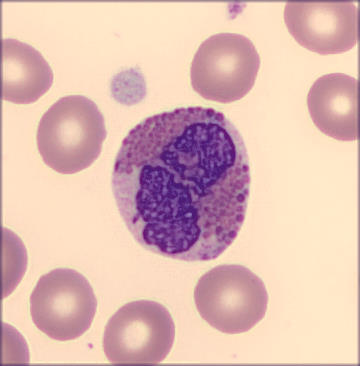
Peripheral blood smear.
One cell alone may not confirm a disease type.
Eosinophil.